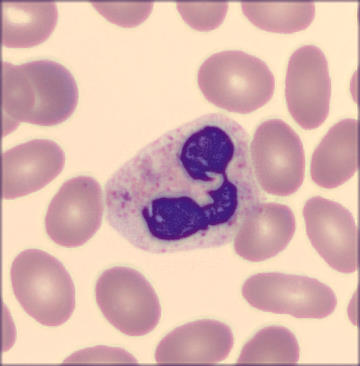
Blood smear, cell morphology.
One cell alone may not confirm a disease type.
Classified as a neutrophil.